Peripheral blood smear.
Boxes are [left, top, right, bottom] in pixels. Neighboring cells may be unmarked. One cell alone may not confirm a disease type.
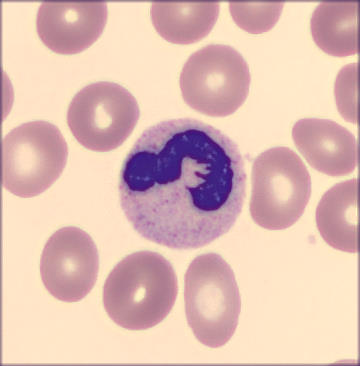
Neutrophil: [117, 116, 247, 251]